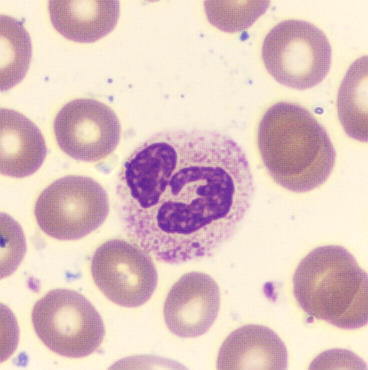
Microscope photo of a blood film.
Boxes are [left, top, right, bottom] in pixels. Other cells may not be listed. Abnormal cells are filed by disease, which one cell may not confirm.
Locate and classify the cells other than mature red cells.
Neutrophil: [114, 123, 256, 266]